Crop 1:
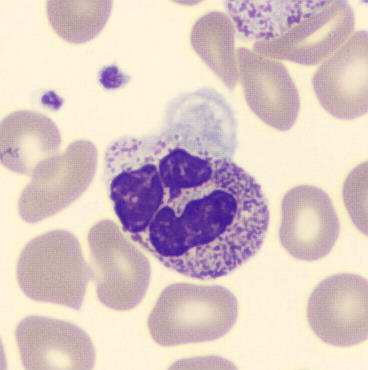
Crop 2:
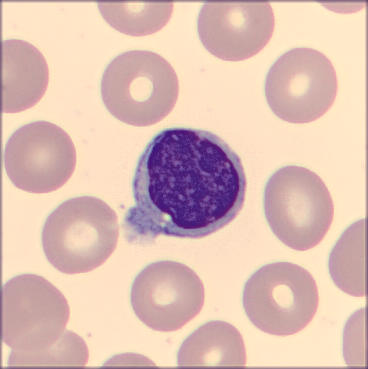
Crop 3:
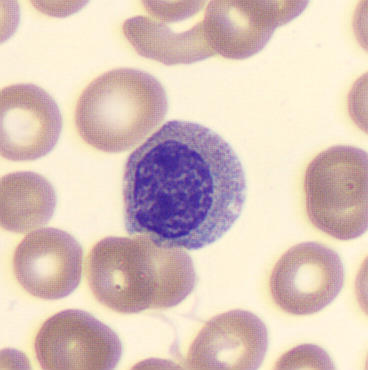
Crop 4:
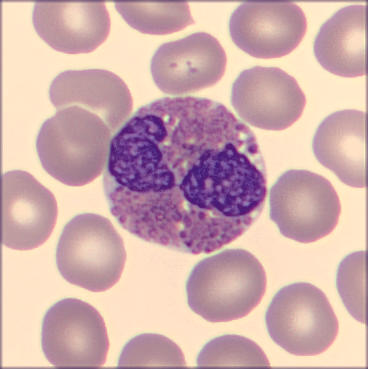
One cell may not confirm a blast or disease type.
Separate pictures from peripheral blood smears.
Crop 1: neutrophil
Crop 2: chronic lymphocytic leukemia cell
Crop 3: myelocyte
Crop 4: eosinophil